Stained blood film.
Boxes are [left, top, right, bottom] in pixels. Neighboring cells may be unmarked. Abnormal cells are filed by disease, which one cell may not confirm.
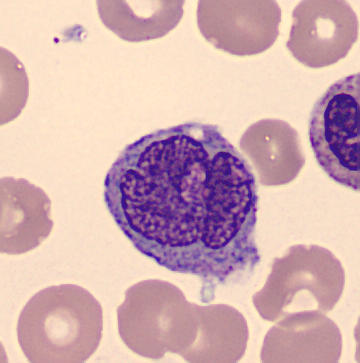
Monoblast: [101, 120, 261, 285]